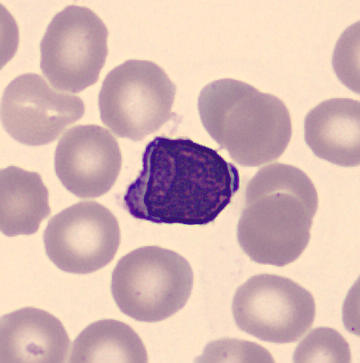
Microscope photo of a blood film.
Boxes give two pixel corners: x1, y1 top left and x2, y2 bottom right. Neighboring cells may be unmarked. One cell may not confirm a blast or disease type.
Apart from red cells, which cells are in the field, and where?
Sézary cell: x1=123 y1=133 x2=238 y2=226